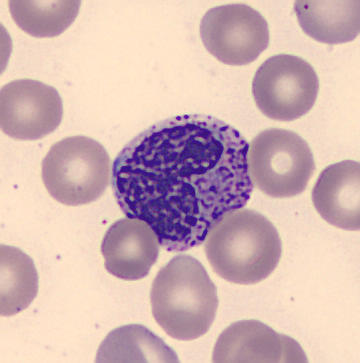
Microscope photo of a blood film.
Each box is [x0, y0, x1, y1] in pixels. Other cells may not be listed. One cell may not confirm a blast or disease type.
Metamyelocyte: [110, 109, 253, 252]